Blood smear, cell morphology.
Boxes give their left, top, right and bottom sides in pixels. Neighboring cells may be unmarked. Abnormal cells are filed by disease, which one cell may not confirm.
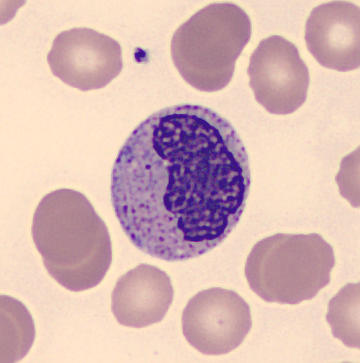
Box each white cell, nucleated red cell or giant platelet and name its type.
Metamyelocyte: left=108, top=103, right=253, bottom=264